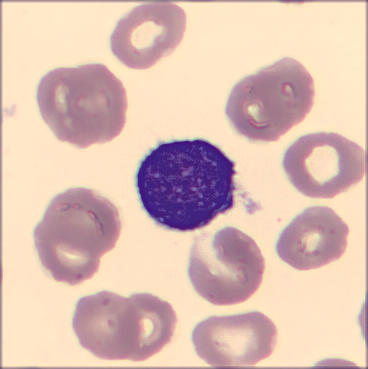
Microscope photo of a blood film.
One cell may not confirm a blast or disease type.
This is a lymphocyte.